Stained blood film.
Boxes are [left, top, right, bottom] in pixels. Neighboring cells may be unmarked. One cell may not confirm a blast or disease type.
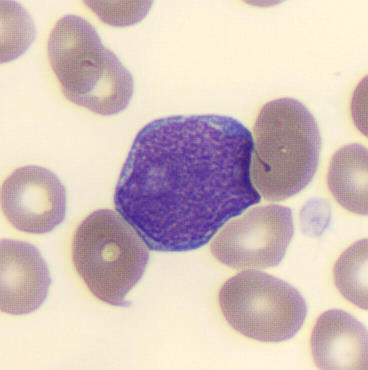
Undifferentiated blast: [111, 107, 262, 253]